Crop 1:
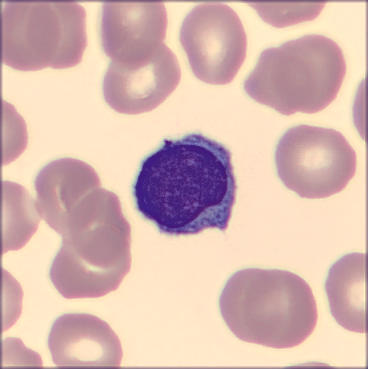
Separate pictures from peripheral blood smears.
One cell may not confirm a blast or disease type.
Lymphocyte.
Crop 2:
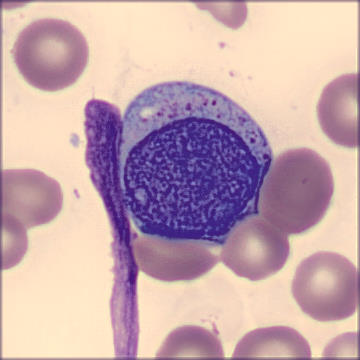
Acute promyelocytic leukemia (AML-M3) cell.
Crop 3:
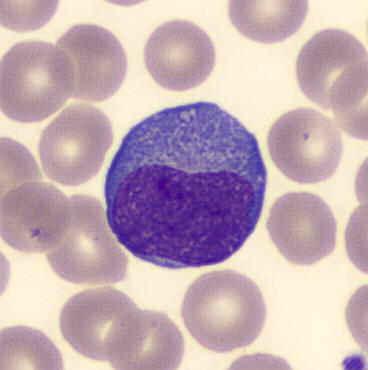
Hyperbasophilic/activated lymphocyte.
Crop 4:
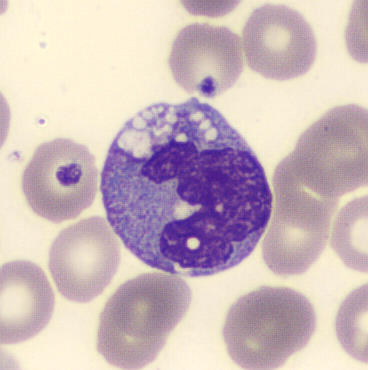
Monocyte.
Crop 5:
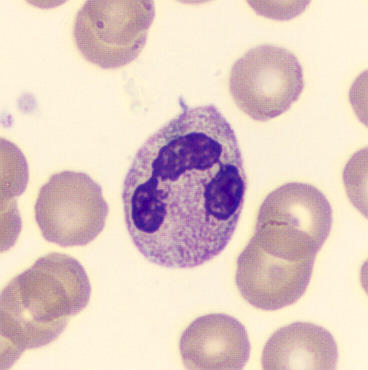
Neutrophil.
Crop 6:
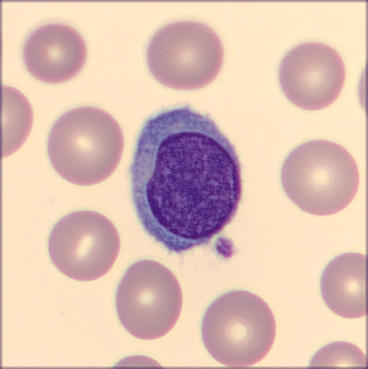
Lymphocyte.
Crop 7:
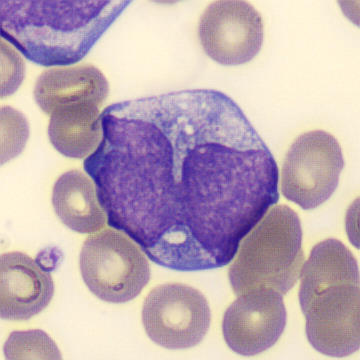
Acute promyelocytic leukemia (AML-M3) cell.
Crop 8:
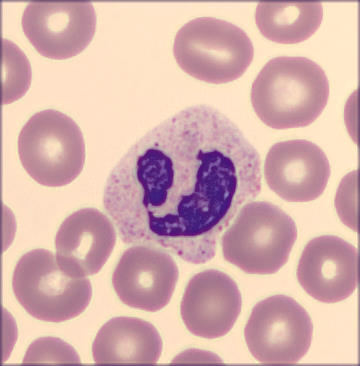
Neutrophil.